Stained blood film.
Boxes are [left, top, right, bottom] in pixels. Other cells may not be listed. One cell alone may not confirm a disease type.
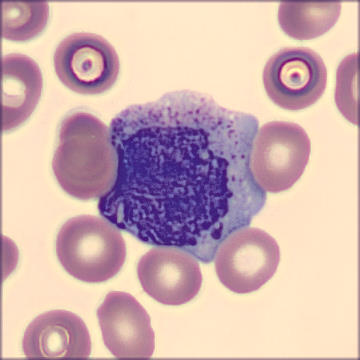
Acute promyelocytic leukemia (AML-M3) cell: [93, 87, 269, 264]